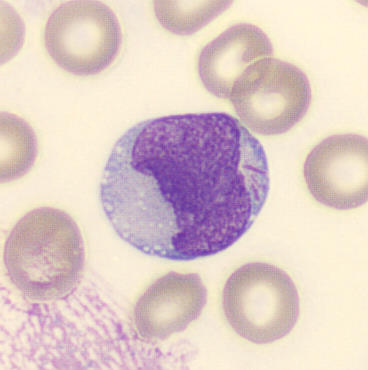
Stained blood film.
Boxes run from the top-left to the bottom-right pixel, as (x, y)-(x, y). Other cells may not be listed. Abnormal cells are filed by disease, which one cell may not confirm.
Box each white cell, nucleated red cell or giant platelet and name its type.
Myeloblast: (94, 104)-(269, 263)